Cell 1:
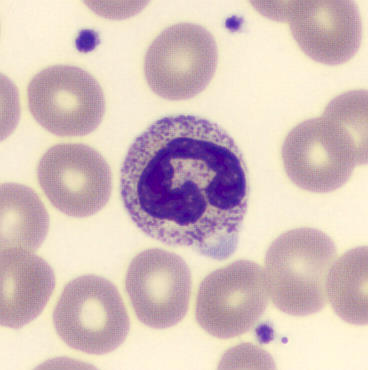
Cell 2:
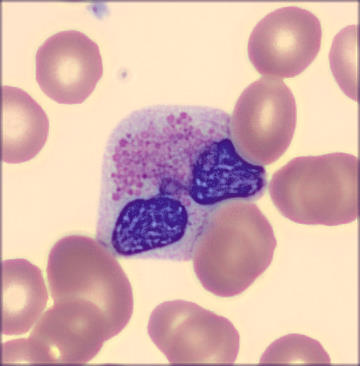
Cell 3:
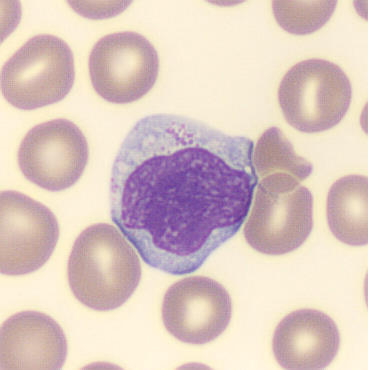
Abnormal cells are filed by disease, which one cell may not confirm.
Cells from blood smears; they may come from different patients.
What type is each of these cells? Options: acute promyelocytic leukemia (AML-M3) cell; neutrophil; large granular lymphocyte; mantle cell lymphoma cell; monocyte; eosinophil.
Cell 1: neutrophil
Cell 2: eosinophil
Cell 3: large granular lymphocyte